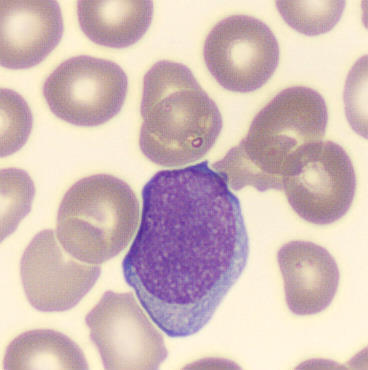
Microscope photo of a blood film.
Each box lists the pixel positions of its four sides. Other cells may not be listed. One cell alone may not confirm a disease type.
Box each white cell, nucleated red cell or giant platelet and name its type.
Undifferentiated blast: left=119, top=156, right=253, bottom=338